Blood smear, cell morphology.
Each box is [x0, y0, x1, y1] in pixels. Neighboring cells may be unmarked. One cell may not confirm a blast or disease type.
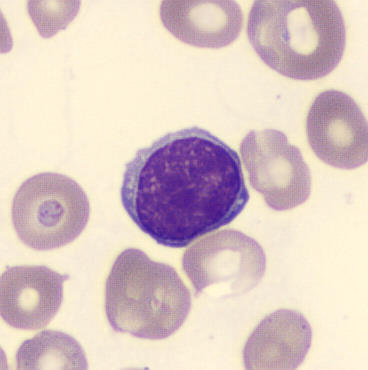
Lymphocyte: [119, 124, 252, 250]